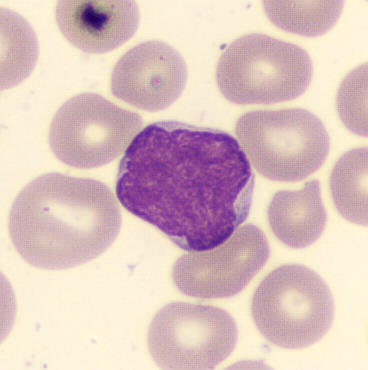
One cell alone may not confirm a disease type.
Blood smear, cell morphology.
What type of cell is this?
This is a mantle cell lymphoma cell.